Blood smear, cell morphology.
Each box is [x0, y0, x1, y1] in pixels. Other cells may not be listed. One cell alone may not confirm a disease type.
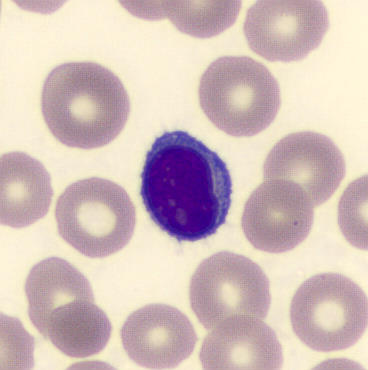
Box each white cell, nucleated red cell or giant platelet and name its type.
Lymphocyte: [138, 127, 235, 242]